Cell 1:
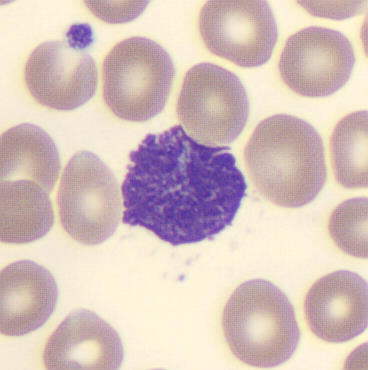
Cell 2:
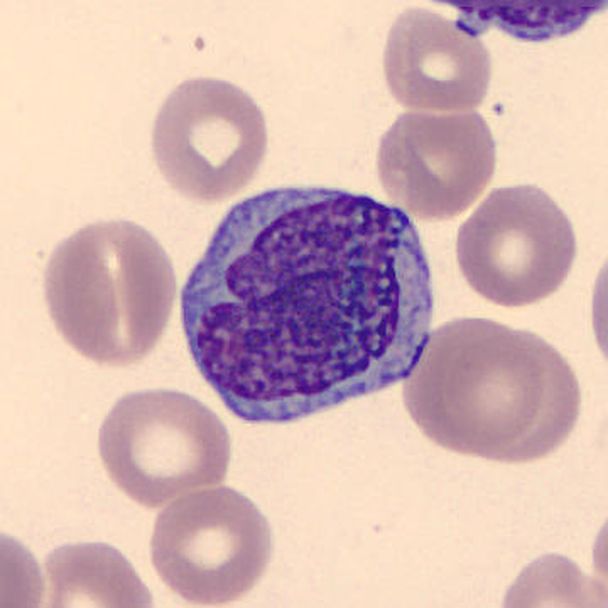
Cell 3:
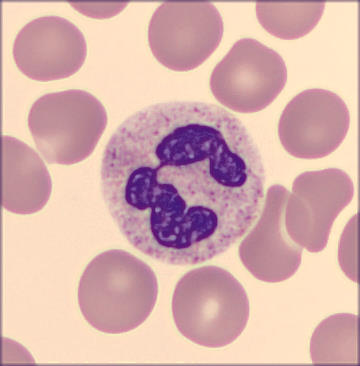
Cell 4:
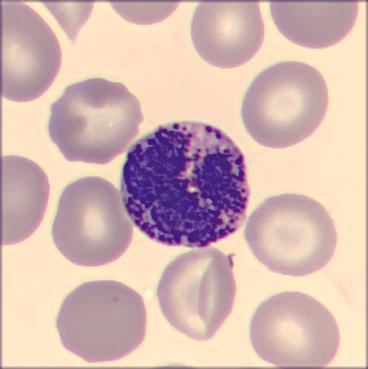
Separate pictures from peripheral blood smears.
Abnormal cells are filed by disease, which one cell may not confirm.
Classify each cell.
Cell 1: lysed cell
Cell 2: monoblast
Cell 3: neutrophil
Cell 4: basophil